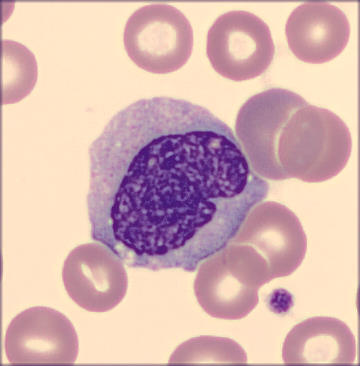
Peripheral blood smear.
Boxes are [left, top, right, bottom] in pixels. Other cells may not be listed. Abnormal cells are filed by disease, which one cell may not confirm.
Monocyte: [86, 95, 263, 275]